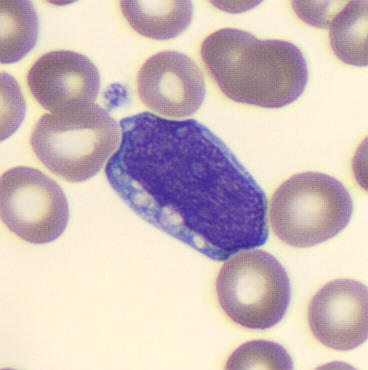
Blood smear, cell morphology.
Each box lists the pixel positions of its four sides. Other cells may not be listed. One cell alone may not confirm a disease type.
Myeloblast: left=101, top=108, right=273, bottom=263